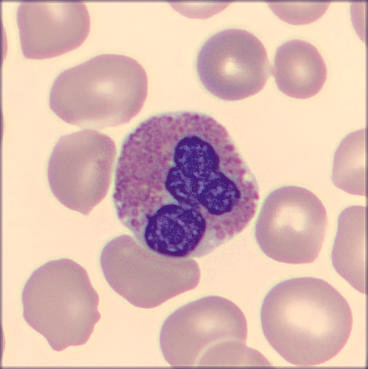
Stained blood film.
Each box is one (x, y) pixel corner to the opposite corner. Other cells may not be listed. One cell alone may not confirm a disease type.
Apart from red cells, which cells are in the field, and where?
Eosinophil: (111, 109) to (259, 261)